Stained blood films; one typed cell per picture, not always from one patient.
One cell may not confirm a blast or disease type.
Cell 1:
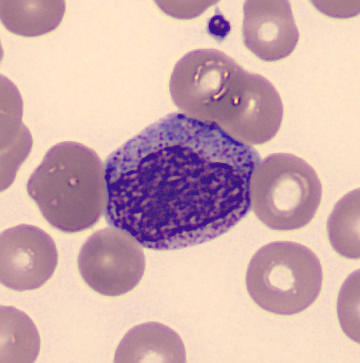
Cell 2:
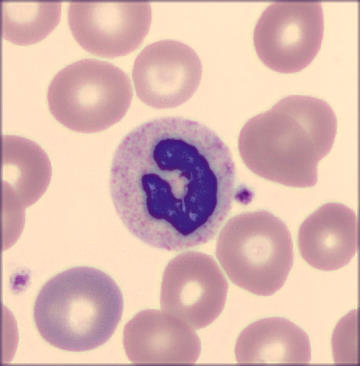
Cell 1: myelocyte
Cell 2: neutrophil